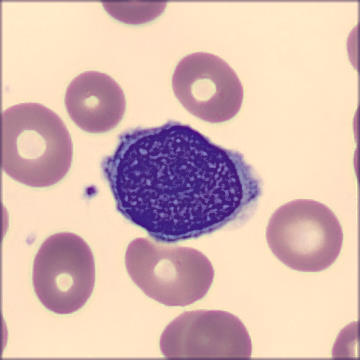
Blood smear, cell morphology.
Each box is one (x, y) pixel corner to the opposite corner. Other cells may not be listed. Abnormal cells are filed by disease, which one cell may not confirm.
Acute promyelocytic leukemia (AML-M3) cell: (101, 119) to (261, 244)